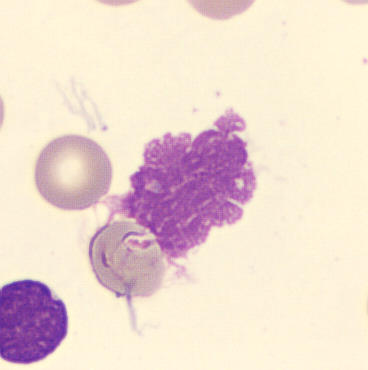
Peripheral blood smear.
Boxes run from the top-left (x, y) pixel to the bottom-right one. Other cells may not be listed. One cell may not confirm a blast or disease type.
(122, 113) to (257, 262): lysed cell